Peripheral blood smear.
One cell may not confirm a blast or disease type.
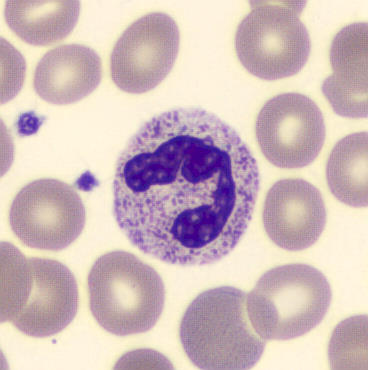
Cell type: neutrophil.